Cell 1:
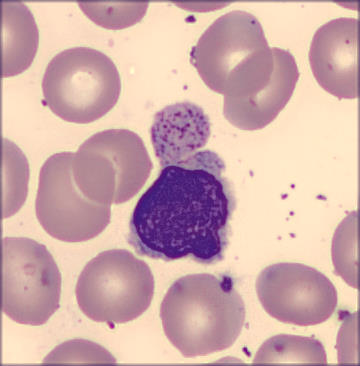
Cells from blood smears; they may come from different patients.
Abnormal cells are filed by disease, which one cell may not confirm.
Large granular lymphocyte.
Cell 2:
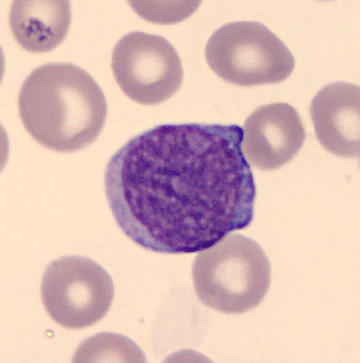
Lymphoblast.
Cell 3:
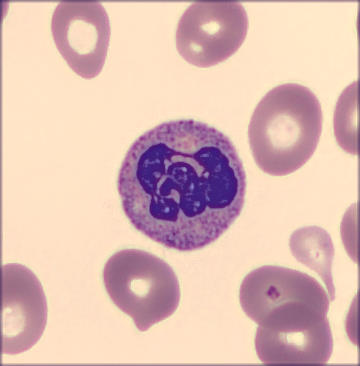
Neutrophil.